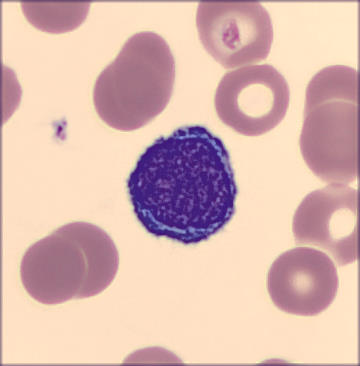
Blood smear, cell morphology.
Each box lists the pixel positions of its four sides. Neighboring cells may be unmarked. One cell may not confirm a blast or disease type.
left=125, top=122, right=239, bottom=247: hyperbasophilic/activated lymphocyte